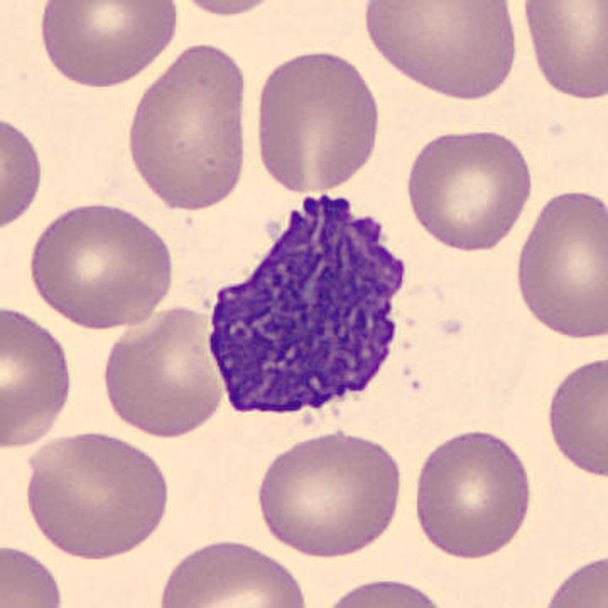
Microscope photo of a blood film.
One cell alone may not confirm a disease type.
This is a lysed cell.